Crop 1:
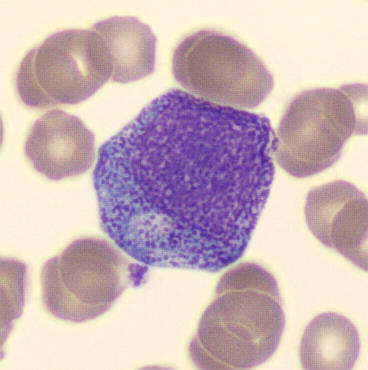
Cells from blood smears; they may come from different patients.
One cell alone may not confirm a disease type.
Promyelocyte.
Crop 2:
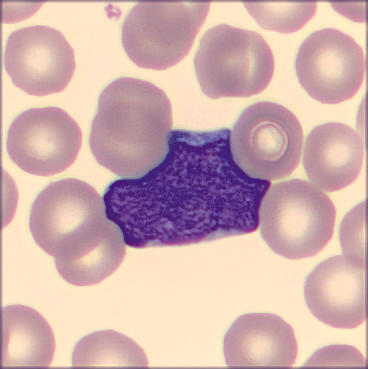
Lymphoblast.
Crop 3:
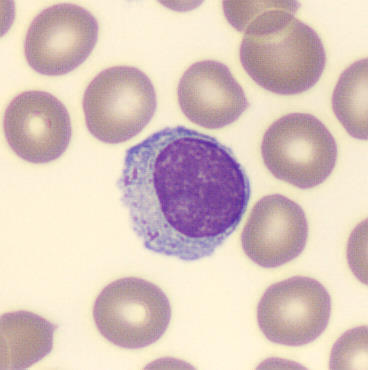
Large granular lymphocyte.
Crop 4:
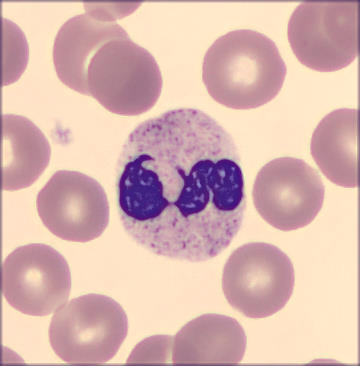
Neutrophil.